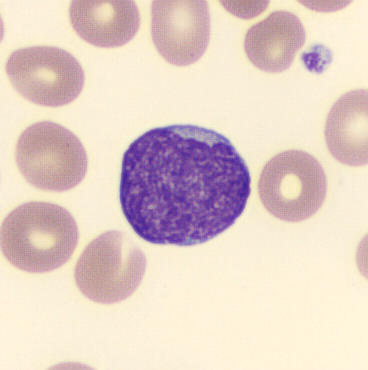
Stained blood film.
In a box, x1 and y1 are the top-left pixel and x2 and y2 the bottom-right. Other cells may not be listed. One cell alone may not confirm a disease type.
Mantle cell lymphoma cell: x1=114 y1=120 x2=252 y2=250